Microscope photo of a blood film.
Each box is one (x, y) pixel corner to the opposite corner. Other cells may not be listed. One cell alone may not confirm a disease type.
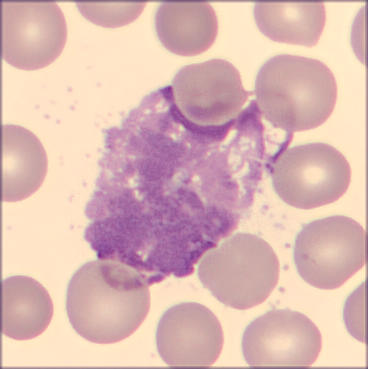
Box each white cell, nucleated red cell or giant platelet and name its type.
Lysed cell: (85, 82) to (265, 289)